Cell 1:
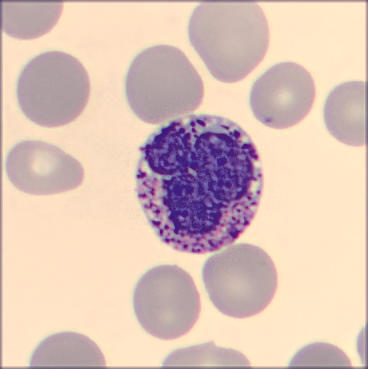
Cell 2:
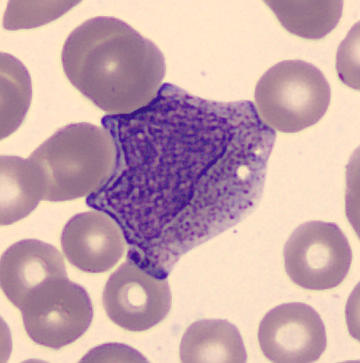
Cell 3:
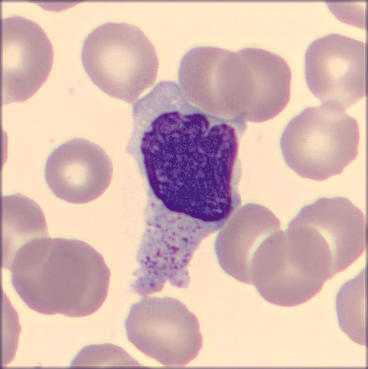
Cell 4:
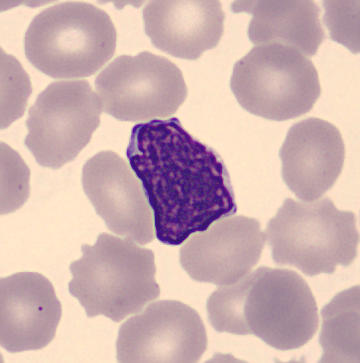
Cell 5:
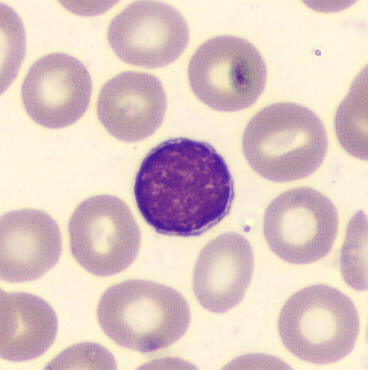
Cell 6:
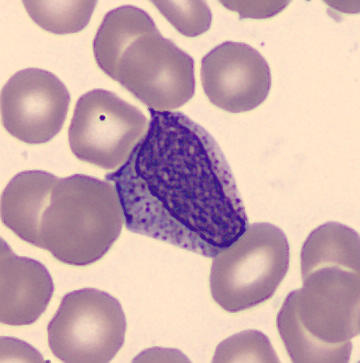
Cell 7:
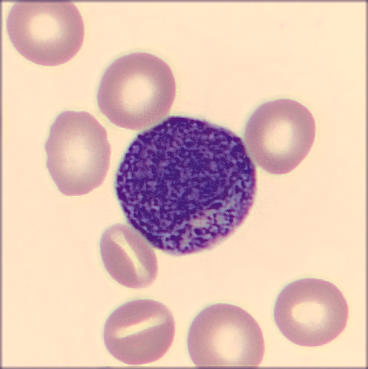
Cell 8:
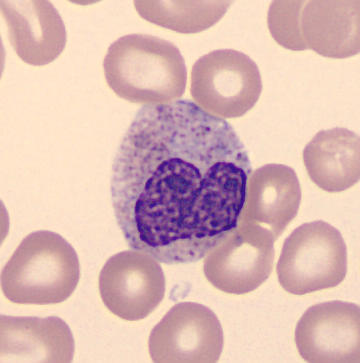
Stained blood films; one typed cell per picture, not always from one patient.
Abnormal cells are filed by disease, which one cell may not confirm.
Cell 1: basophil
Cell 2: promyelocyte
Cell 3: large granular lymphocyte
Cell 4: follicular lymphoma cell
Cell 5: lymphocyte
Cell 6: myelocyte
Cell 7: myelocyte
Cell 8: metamyelocyte